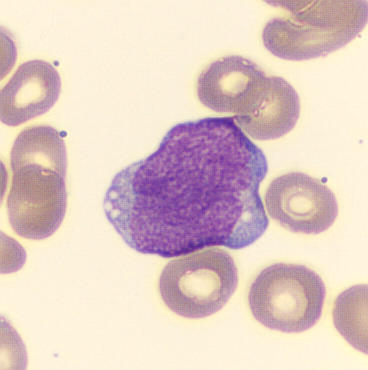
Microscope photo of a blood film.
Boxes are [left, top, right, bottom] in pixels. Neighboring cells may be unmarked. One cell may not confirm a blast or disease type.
Acute promyelocytic leukemia (AML-M3) cell: [101, 116, 273, 261]